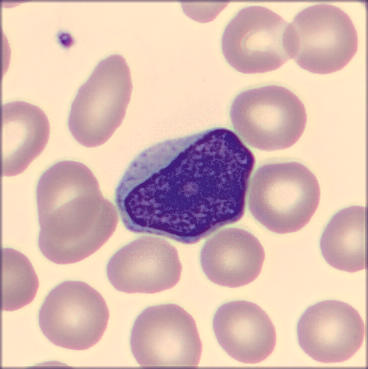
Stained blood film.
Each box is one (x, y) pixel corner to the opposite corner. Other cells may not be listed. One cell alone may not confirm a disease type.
Chronic lymphocytic leukemia cell: (113, 124) to (255, 245)